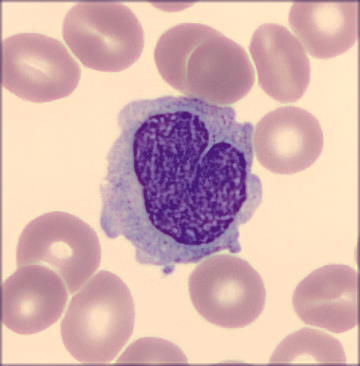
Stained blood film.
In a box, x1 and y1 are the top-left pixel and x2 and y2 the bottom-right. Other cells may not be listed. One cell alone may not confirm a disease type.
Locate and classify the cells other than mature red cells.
Monocyte: x1=97 y1=93 x2=261 y2=266